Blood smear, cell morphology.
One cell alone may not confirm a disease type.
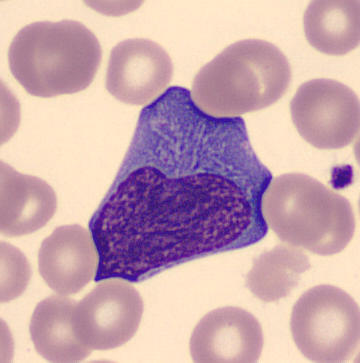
The cell is a hyperbasophilic/activated lymphocyte.